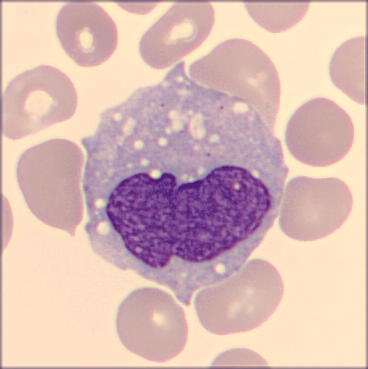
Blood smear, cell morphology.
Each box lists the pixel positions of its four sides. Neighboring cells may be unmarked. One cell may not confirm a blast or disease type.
Monocyte: left=80, top=56, right=289, bottom=305